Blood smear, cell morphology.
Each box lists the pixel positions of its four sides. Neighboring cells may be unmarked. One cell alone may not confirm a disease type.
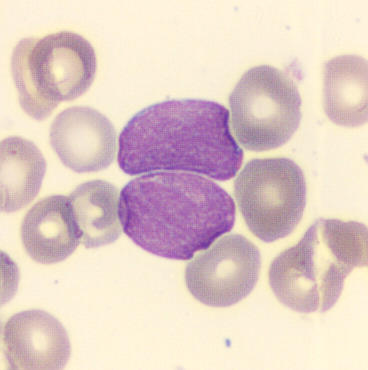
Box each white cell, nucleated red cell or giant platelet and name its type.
Lymphoblast: left=114, top=160, right=234, bottom=249
Lymphoblast: left=116, top=95, right=243, bottom=184